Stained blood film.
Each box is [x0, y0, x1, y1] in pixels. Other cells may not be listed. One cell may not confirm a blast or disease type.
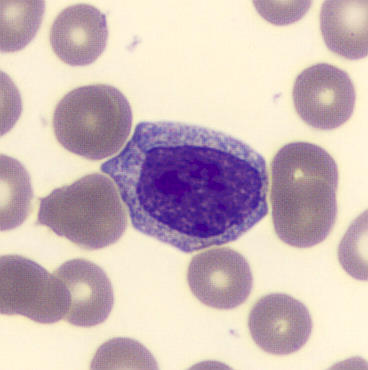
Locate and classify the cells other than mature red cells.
Myelocyte: [101, 117, 273, 255]